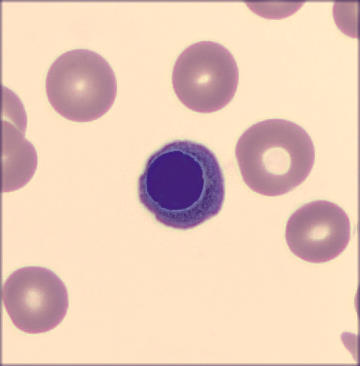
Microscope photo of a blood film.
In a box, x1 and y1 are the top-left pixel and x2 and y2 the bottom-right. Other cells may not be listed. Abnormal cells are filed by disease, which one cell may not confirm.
x1=137 y1=136 x2=225 y2=229: erythroblast